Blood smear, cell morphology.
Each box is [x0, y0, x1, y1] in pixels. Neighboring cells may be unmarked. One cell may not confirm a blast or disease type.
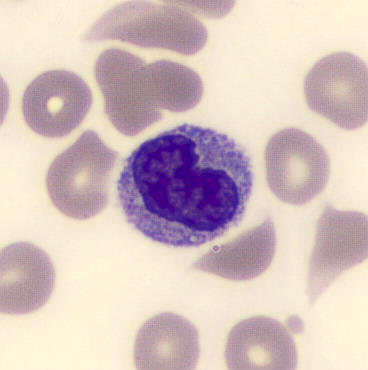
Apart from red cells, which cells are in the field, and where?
Metamyelocyte: [116, 120, 258, 251]